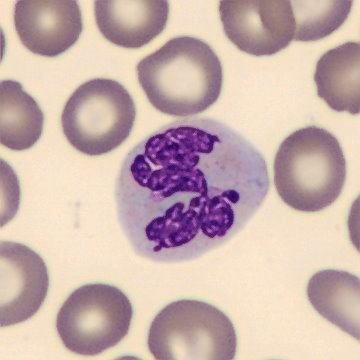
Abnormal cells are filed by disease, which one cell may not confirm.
Stained blood film.
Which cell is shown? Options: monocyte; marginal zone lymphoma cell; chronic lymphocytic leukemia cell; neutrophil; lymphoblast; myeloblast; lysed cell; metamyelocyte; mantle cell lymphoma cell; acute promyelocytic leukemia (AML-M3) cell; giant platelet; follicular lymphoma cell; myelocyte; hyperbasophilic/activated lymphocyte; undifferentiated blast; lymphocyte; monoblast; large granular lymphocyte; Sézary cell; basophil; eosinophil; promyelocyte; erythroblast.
Neutrophil.